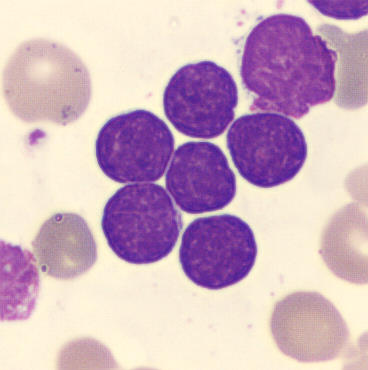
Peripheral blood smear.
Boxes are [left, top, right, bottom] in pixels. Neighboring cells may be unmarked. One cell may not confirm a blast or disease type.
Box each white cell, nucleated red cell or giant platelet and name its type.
Follicular lymphoma cell: [92, 106, 175, 184]
Follicular lymphoma cell: [99, 181, 182, 265]
Follicular lymphoma cell: [162, 60, 237, 139]
Follicular lymphoma cell: [166, 139, 239, 215]
Follicular lymphoma cell: [177, 211, 258, 291]
Follicular lymphoma cell: [228, 111, 298, 195]
Lysed cell: [248, 10, 330, 114]
7 cells are marked: follicular lymphoma cell (6) and lysed cell (1).